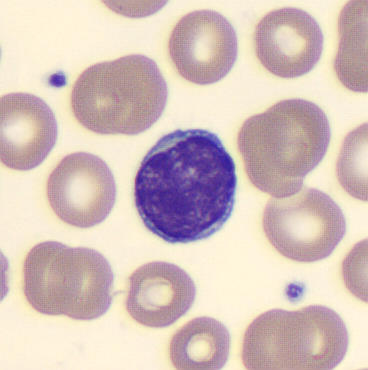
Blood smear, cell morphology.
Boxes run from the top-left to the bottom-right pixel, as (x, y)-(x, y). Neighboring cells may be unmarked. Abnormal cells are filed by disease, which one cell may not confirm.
(131, 124)-(241, 246): chronic lymphocytic leukemia cell